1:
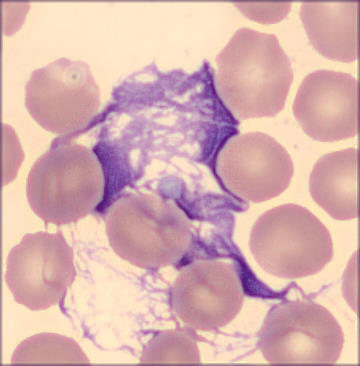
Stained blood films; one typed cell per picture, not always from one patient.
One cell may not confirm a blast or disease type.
Lysed cell.
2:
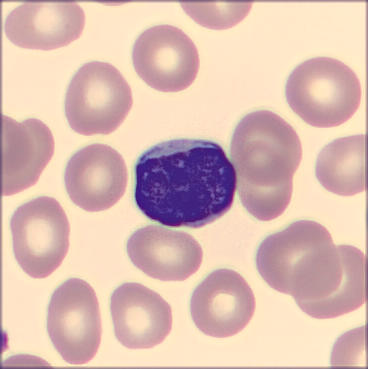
Chronic lymphocytic leukemia cell.
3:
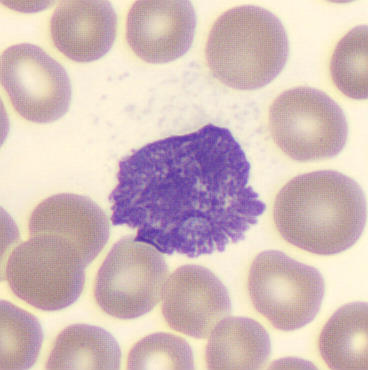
Lysed cell.
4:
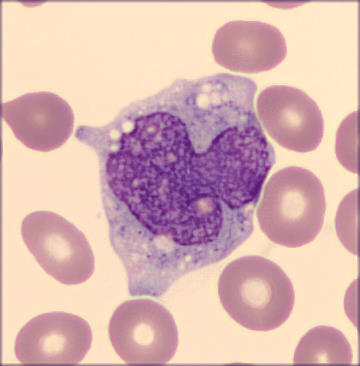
Monocyte.